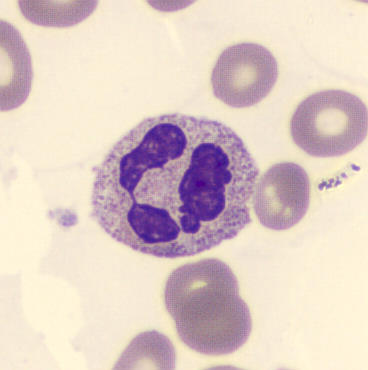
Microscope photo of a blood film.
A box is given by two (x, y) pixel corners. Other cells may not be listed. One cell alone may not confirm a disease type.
Neutrophil: (89, 107)-(260, 260)